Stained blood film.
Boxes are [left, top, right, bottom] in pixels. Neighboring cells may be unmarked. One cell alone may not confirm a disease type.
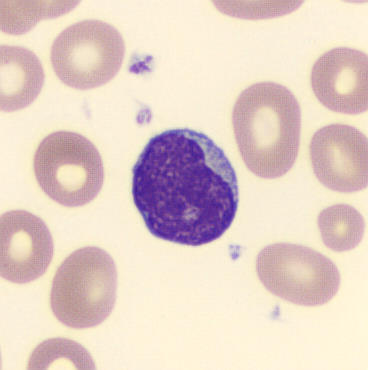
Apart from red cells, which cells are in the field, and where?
Mantle cell lymphoma cell: [128, 125, 241, 248]